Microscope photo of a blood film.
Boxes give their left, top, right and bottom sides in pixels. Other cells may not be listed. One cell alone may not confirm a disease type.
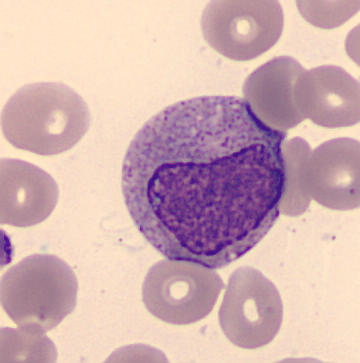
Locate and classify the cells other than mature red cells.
Myelocyte: left=119, top=94, right=292, bottom=271